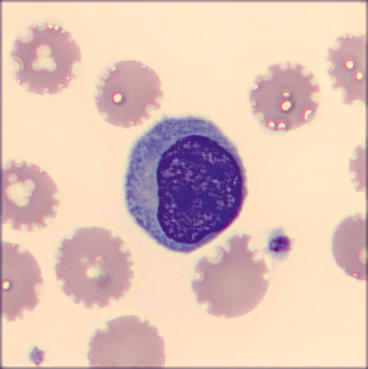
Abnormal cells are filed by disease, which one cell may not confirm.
Stained blood film.
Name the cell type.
The cell is a lymphocyte.